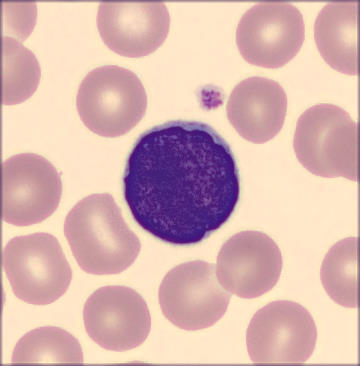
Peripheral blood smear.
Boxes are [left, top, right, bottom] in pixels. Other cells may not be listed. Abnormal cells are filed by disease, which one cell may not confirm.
Sézary cell: [121, 118, 241, 245]